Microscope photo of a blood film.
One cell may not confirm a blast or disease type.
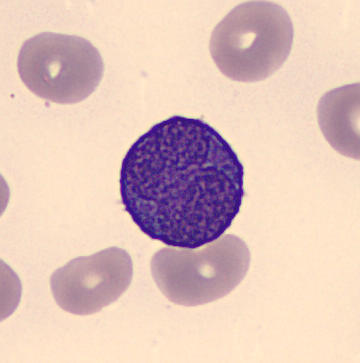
Acute promyelocytic leukemia (AML-M3) cell.